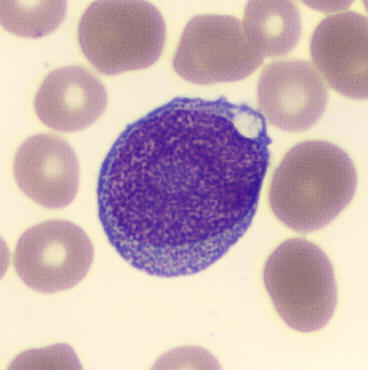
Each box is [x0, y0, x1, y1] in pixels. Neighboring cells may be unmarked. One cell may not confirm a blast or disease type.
Stained blood film.
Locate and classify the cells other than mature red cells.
Monoblast: [94, 93, 271, 279]